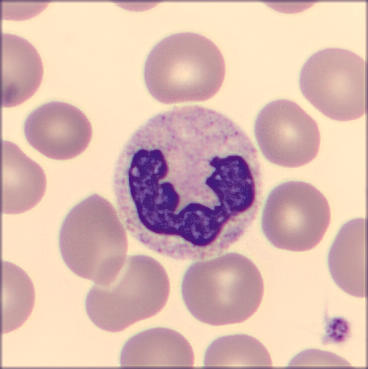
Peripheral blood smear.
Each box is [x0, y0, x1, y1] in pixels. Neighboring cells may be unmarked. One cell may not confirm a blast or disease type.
Neutrophil: [112, 105, 263, 262]